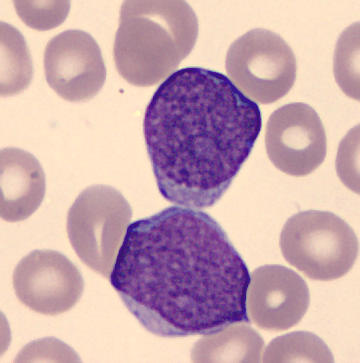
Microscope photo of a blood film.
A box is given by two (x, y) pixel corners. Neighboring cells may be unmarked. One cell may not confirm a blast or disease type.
Lymphoblast: (108, 204)-(250, 340)
Lymphoblast: (140, 64)-(261, 210)